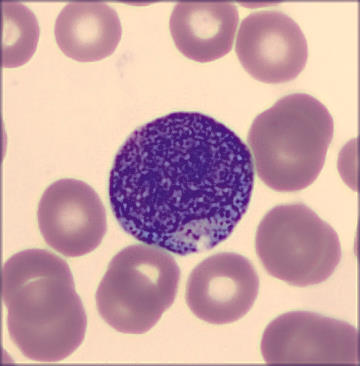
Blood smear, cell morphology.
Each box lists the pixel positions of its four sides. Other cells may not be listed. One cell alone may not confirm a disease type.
Myelocyte: left=106, top=107, right=255, bottom=255